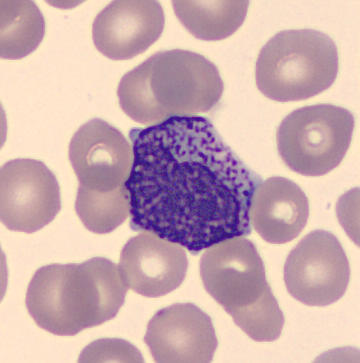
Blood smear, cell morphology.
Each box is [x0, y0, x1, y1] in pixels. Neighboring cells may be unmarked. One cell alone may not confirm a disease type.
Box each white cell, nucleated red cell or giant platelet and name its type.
Metamyelocyte: [120, 112, 259, 255]